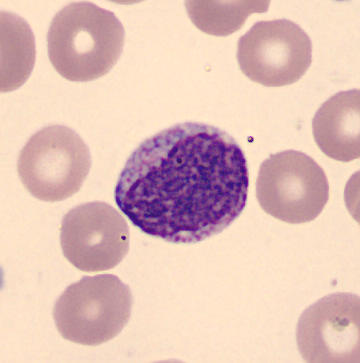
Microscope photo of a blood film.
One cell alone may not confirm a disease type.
Myelocyte.